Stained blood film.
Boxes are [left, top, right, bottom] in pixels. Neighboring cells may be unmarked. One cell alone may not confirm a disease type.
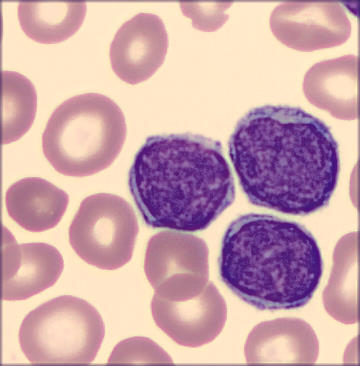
Chronic lymphocytic leukemia cell: [126, 131, 235, 232]
Chronic lymphocytic leukemia cell: [217, 211, 322, 312]
Chronic lymphocytic leukemia cell: [227, 100, 341, 216]
3 cells are marked: chronic lymphocytic leukemia cell (3).